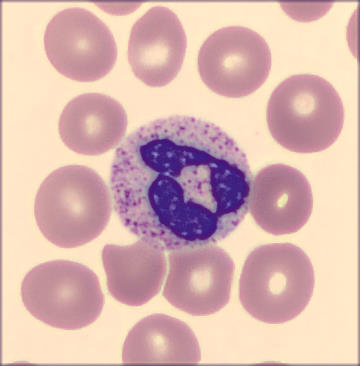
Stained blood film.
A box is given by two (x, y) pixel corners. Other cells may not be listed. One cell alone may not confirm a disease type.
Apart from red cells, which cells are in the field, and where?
Neutrophil: (109, 113)-(253, 250)